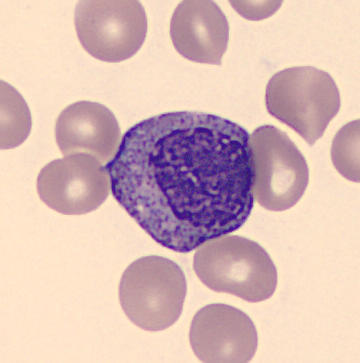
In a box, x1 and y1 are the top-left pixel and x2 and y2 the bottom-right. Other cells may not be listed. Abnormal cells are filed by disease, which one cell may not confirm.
Blood smear, cell morphology.
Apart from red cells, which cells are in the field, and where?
Myelocyte: x1=107 y1=105 x2=258 y2=253